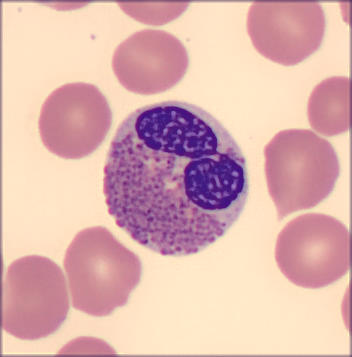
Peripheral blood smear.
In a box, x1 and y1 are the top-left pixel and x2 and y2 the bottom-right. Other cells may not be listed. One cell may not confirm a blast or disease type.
x1=100 y1=100 x2=249 y2=258: eosinophil